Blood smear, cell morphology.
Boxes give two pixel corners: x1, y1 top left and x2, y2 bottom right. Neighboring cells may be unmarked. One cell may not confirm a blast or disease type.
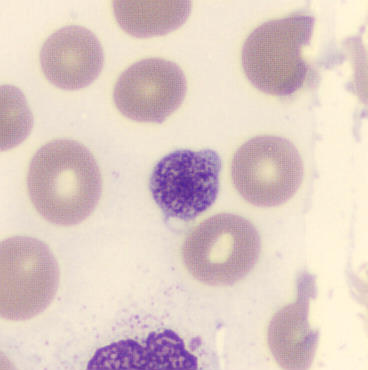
x1=149 y1=145 x2=223 y2=224: giant platelet